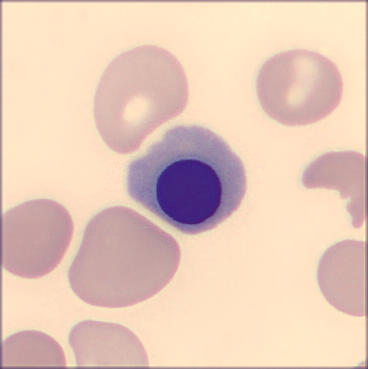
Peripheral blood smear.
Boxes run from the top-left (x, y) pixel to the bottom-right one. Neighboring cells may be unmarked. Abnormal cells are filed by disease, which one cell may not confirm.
(127, 122) to (246, 235): erythroblast